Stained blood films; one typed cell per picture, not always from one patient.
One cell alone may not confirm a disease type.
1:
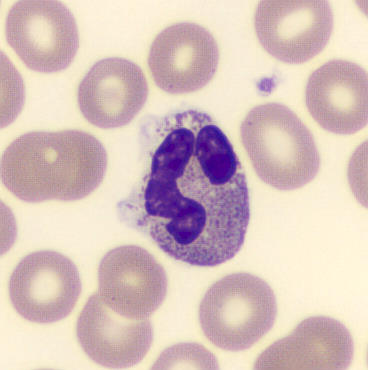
Neutrophil.
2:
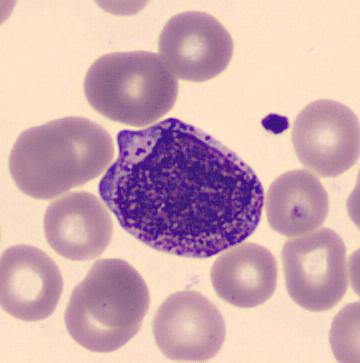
Myelocyte.
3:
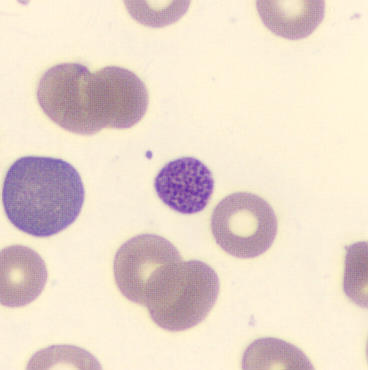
Giant platelet.
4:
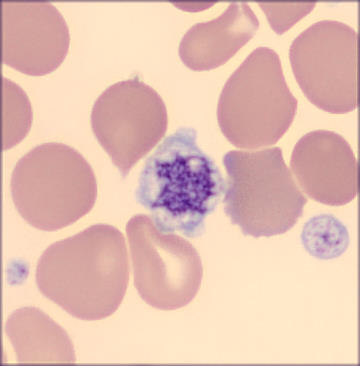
Giant platelet.